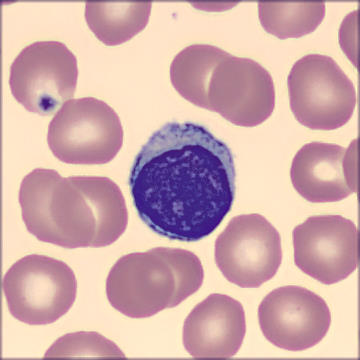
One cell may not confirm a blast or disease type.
Stained blood film.
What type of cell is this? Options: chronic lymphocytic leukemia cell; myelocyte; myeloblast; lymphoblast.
Chronic lymphocytic leukemia cell.